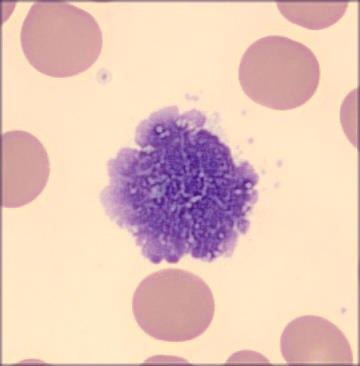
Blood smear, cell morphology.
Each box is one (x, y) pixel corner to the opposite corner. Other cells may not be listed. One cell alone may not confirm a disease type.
(99, 106) to (258, 266): lysed cell